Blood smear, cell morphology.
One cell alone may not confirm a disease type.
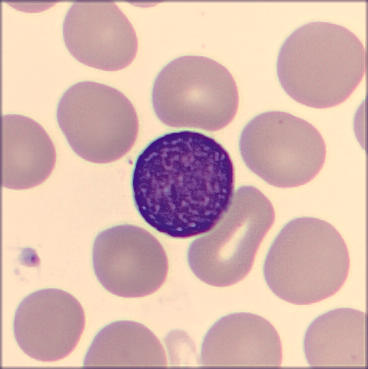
Lymphoblast.